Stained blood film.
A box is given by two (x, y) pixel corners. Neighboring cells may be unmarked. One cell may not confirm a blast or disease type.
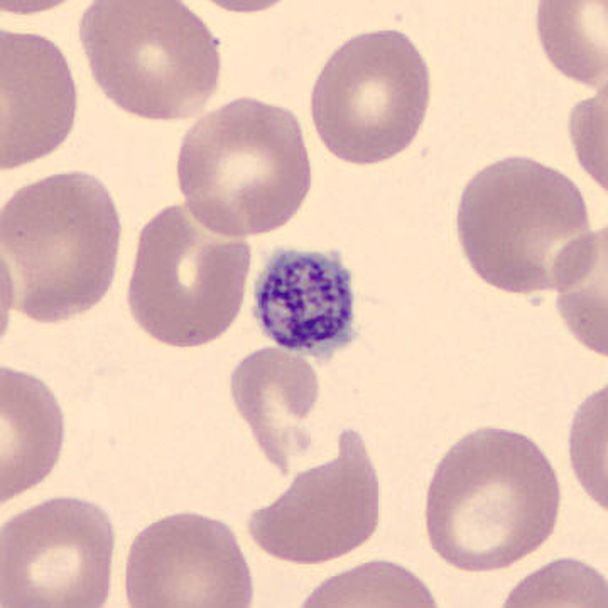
Giant platelet: (253, 252)-(355, 354)